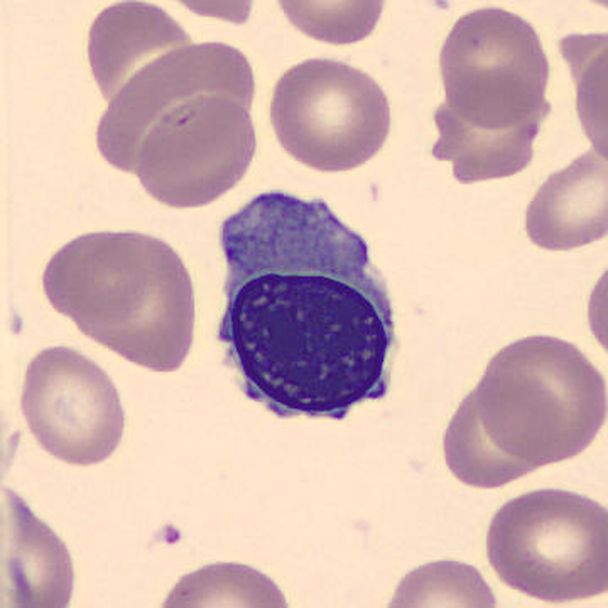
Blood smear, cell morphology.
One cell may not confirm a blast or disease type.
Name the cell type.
Erythroblast.